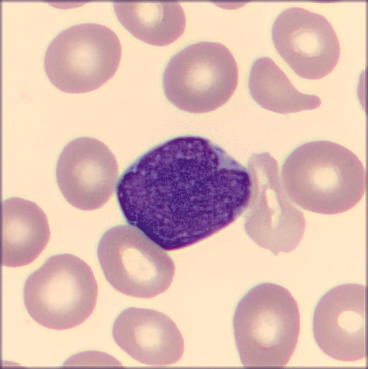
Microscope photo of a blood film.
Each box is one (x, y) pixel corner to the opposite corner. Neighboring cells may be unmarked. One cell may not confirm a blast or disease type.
Lymphoblast: (113, 133) to (253, 251)